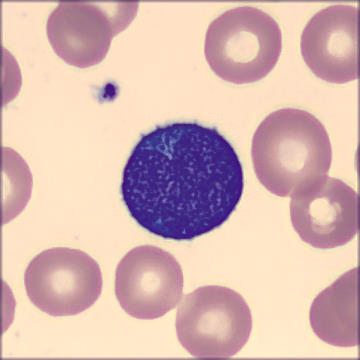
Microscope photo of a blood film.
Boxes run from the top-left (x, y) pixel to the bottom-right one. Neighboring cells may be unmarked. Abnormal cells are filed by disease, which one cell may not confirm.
(119, 118) to (246, 242): undifferentiated blast